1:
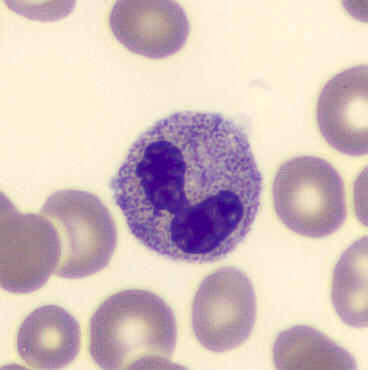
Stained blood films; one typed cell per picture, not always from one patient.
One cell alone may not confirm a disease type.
Neutrophil.
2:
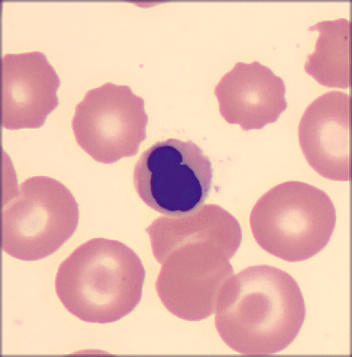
Erythroblast.